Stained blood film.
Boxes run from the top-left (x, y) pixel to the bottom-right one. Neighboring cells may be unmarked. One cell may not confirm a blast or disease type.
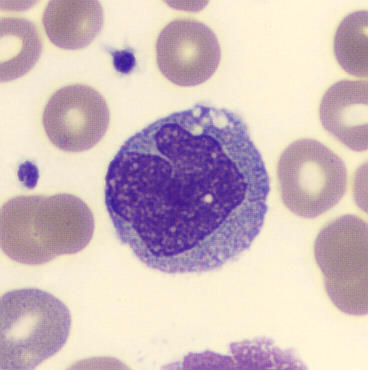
(101, 100) to (275, 278): monocyte